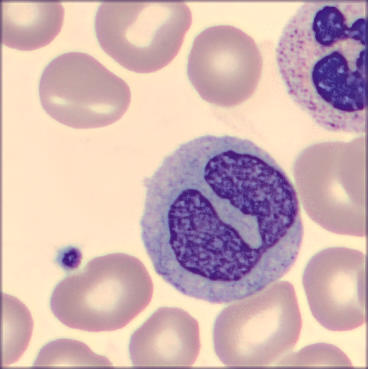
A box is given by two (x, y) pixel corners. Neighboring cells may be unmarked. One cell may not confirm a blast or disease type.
Peripheral blood smear.
(140, 133)-(303, 304): monocyte
(258, 7)-(368, 113): neutrophil